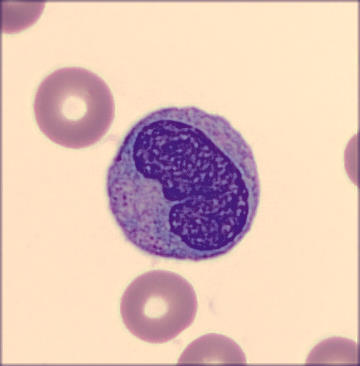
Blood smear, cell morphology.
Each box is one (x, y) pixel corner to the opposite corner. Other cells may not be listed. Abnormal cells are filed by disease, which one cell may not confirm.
Monocyte: (104, 104) to (262, 263)